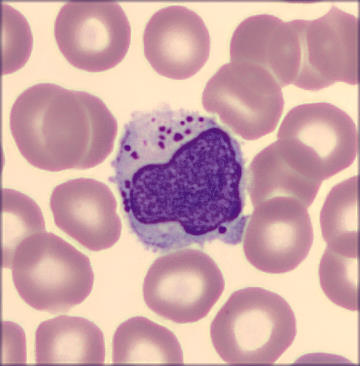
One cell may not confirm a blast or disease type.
Peripheral blood smear.
The cell is a large granular lymphocyte.